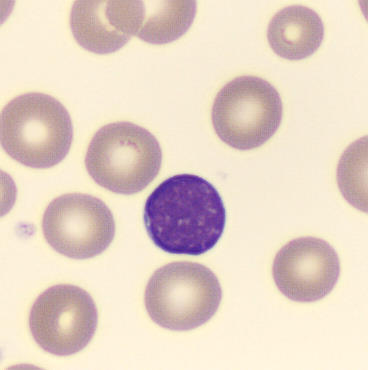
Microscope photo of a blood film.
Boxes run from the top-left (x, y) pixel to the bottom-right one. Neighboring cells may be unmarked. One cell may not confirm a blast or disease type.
Follicular lymphoma cell: (140, 170) to (229, 257)